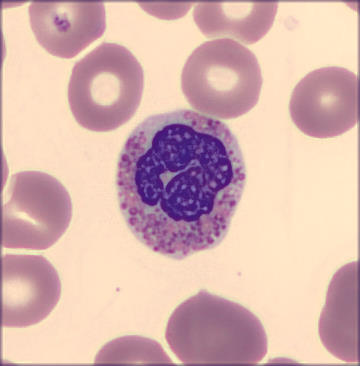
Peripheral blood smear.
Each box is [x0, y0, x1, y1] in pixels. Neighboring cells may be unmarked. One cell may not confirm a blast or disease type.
[113, 106, 248, 258]: eosinophil